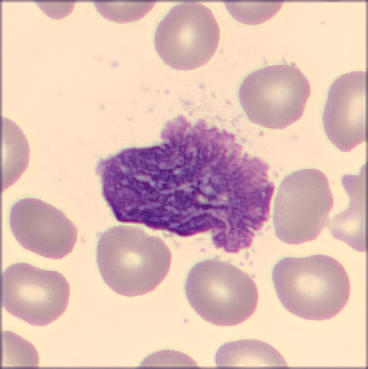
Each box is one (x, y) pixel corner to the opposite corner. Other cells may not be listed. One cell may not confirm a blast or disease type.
Peripheral blood smear.
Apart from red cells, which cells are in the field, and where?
Lysed cell: (95, 117) to (274, 256)